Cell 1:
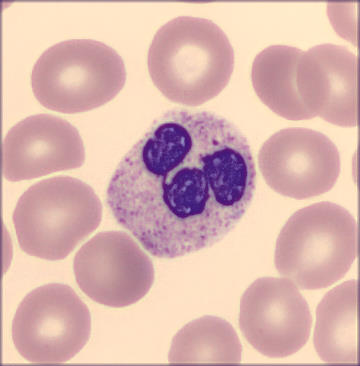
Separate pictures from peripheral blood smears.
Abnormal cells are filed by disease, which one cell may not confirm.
Neutrophil.
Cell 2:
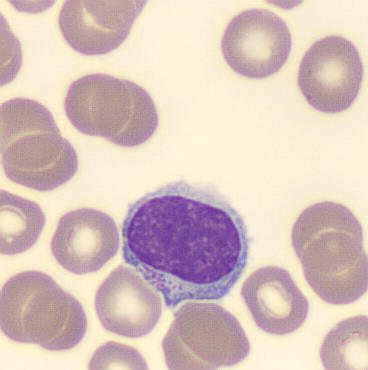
Large granular lymphocyte.
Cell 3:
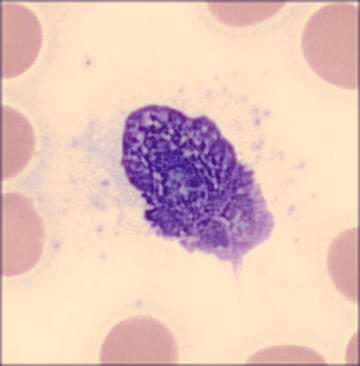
Lysed cell.
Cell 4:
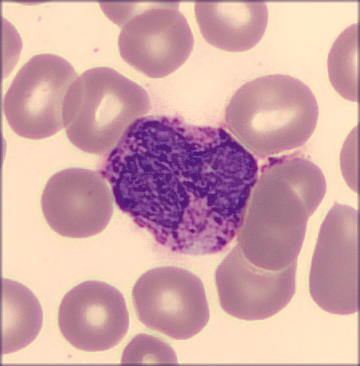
Basophil.